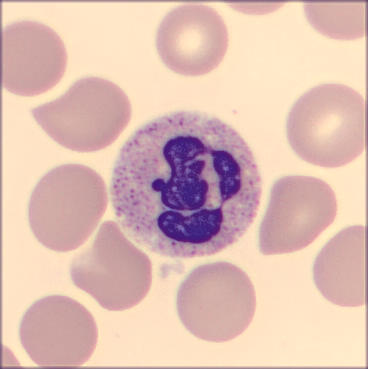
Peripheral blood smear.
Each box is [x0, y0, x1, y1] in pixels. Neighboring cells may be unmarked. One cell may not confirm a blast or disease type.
Neutrophil: [110, 107, 262, 259]